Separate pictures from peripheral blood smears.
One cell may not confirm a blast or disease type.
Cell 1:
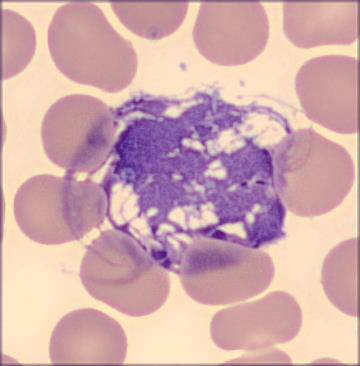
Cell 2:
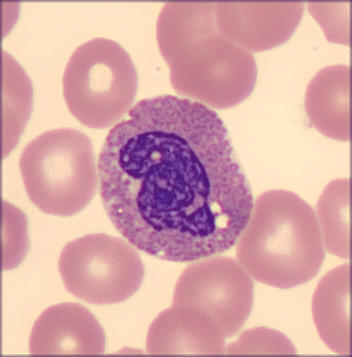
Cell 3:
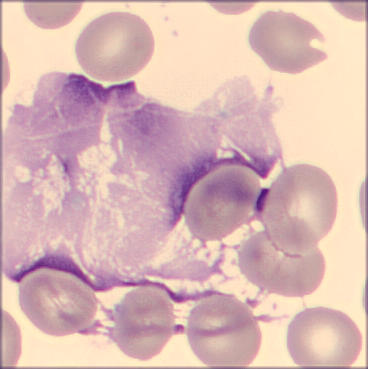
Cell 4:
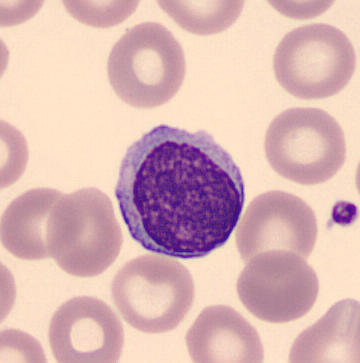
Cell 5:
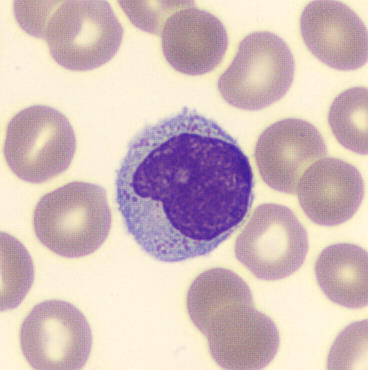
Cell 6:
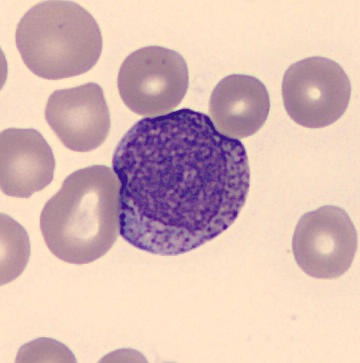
Cell 1: lysed cell
Cell 2: eosinophil
Cell 3: lysed cell
Cell 4: chronic lymphocytic leukemia cell
Cell 5: large granular lymphocyte
Cell 6: myelocyte